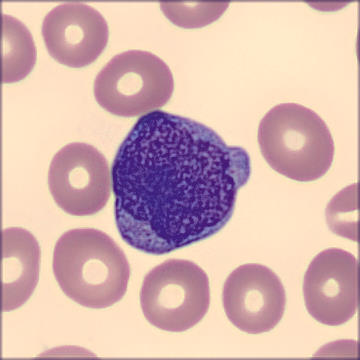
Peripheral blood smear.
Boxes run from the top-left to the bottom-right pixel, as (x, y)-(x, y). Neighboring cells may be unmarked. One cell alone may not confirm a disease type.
Acute promyelocytic leukemia (AML-M3) cell: (108, 110)-(247, 256)